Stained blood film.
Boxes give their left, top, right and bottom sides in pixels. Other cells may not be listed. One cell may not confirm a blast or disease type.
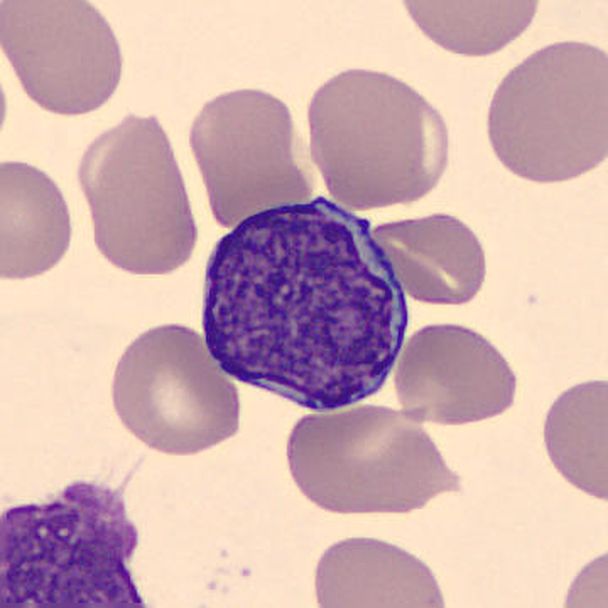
Chronic lymphocytic leukemia cell: left=203, top=196, right=407, bottom=416